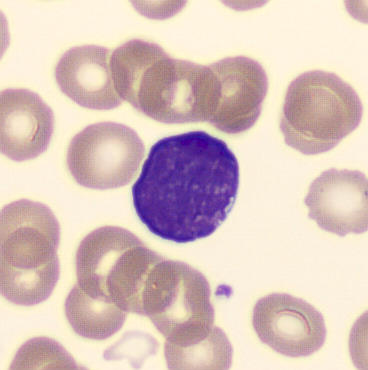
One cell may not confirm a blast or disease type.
Stained blood film.
Cell type: mantle cell lymphoma cell.